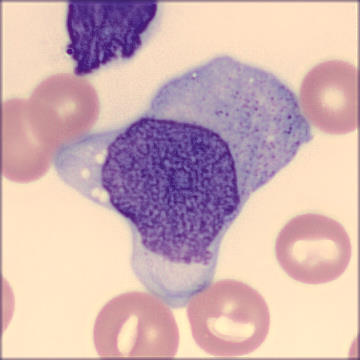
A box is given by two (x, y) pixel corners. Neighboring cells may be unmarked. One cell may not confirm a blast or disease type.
Peripheral blood smear.
(101, 52)-(309, 308): monoblast